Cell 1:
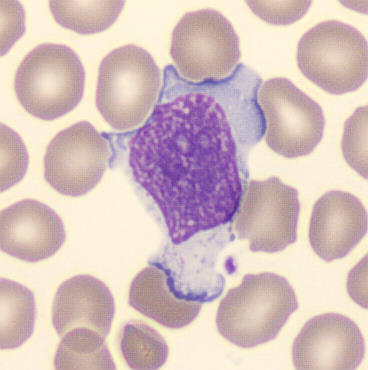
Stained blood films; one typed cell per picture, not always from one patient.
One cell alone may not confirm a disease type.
Hyperbasophilic/activated lymphocyte.
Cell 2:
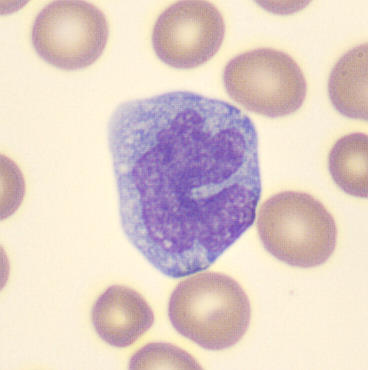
Monocyte.